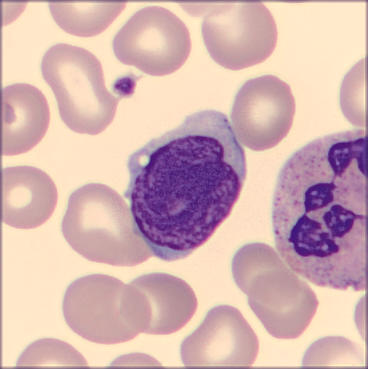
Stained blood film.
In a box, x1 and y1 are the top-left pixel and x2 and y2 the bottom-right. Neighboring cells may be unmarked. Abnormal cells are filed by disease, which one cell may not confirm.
Sézary cell: x1=124 y1=110 x2=248 y2=261
Neutrophil: x1=279 y1=106 x2=368 y2=280